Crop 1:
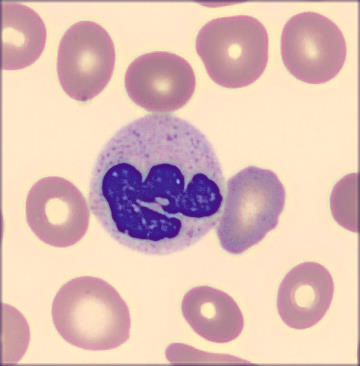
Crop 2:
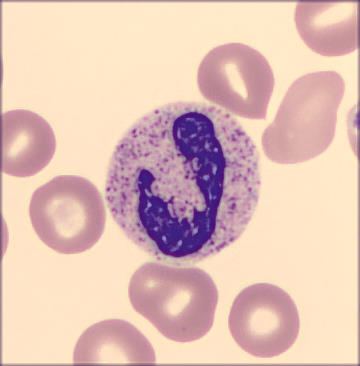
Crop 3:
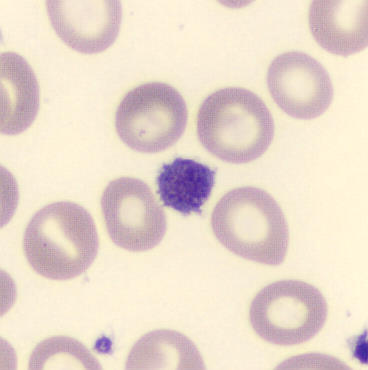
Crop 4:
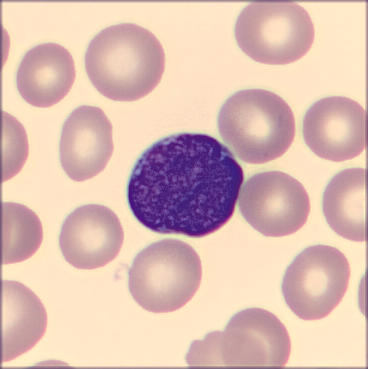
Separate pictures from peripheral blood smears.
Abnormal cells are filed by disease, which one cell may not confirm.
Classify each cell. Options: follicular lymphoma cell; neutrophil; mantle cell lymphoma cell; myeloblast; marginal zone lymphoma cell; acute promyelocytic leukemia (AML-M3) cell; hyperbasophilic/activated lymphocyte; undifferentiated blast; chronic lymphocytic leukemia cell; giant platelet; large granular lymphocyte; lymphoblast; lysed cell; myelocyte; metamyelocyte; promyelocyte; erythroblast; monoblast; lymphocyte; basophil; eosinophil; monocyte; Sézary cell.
Crop 1: neutrophil
Crop 2: neutrophil
Crop 3: giant platelet
Crop 4: lymphoblast